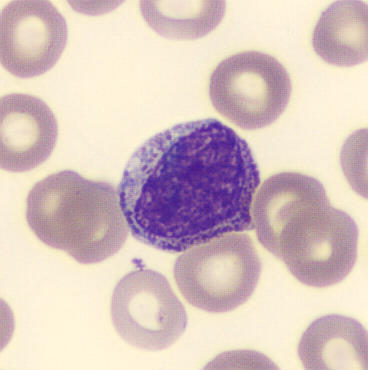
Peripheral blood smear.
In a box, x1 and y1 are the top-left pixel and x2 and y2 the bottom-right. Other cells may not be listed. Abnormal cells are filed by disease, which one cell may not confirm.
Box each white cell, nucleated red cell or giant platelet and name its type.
Myelocyte: x1=118 y1=116 x2=262 y2=254